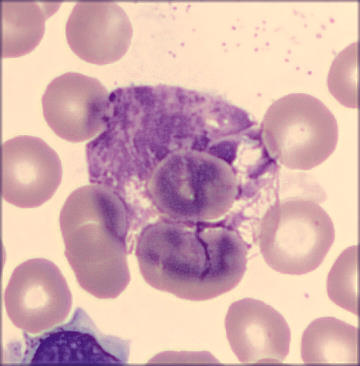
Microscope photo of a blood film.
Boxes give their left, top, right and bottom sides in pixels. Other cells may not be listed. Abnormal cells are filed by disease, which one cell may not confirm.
Lysed cell: left=88, top=82, right=276, bottom=299